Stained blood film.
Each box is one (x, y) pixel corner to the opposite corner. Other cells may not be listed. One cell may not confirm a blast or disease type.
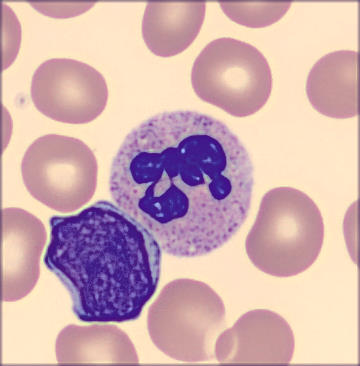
(45, 201) to (161, 322): lymphocyte
(108, 106) to (255, 257): neutrophil